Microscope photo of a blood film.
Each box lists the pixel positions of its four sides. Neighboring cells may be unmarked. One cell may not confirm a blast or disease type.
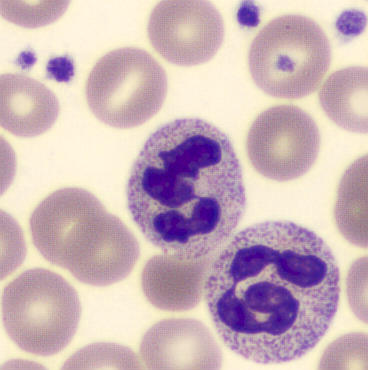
Neutrophil: left=203, top=216, right=341, bottom=367